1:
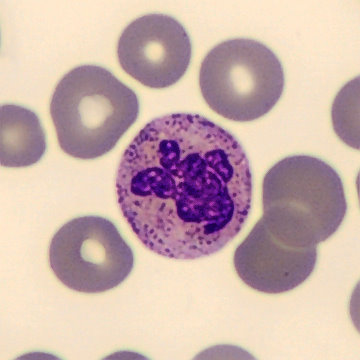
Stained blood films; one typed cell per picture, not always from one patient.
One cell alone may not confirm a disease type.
Neutrophil.
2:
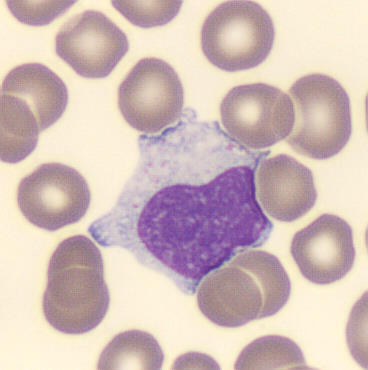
Large granular lymphocyte.
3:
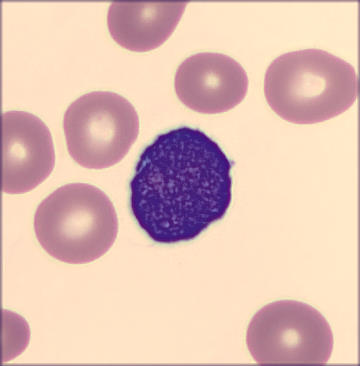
Lymphoblast.
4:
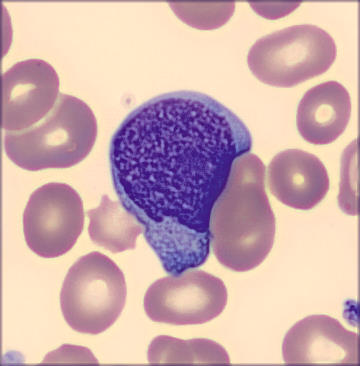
Undifferentiated blast.
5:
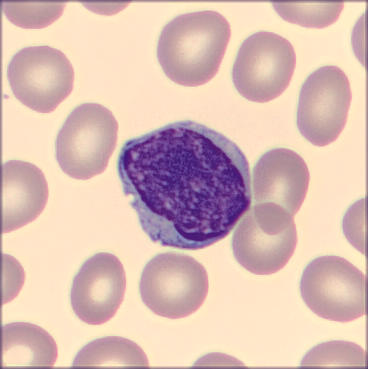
Chronic lymphocytic leukemia cell.
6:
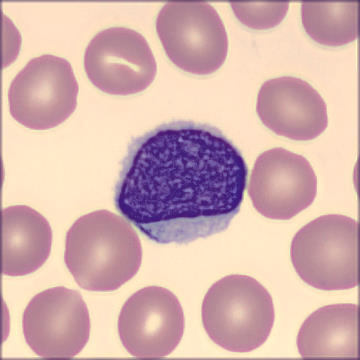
Chronic lymphocytic leukemia cell.
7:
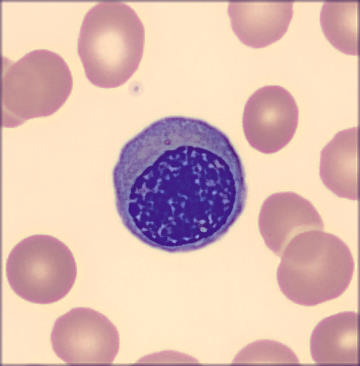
Erythroblast.
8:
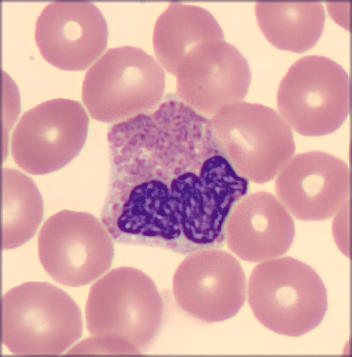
Eosinophil.